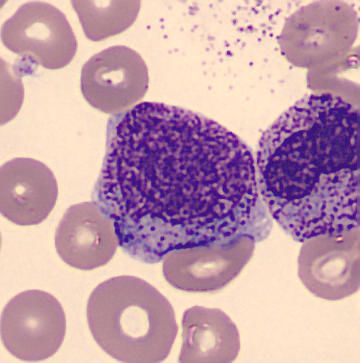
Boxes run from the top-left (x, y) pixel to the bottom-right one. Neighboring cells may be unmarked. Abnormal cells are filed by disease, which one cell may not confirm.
Peripheral blood smear.
(90, 99) to (274, 276): promyelocyte